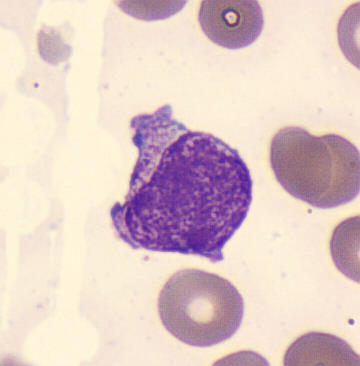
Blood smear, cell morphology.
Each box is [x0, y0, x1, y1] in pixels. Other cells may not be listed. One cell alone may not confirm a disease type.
Mantle cell lymphoma cell: [107, 108, 255, 264]